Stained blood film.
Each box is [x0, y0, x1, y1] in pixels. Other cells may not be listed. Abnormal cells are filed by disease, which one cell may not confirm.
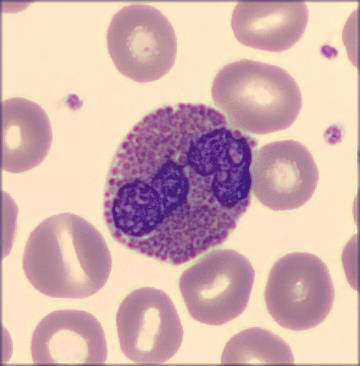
Eosinophil: [100, 101, 255, 267]